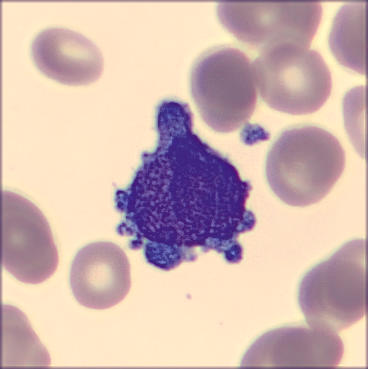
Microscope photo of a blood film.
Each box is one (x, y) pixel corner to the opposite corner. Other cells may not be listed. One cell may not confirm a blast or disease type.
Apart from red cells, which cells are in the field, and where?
Acute promyelocytic leukemia (AML-M3) cell: (111, 102) to (254, 271)